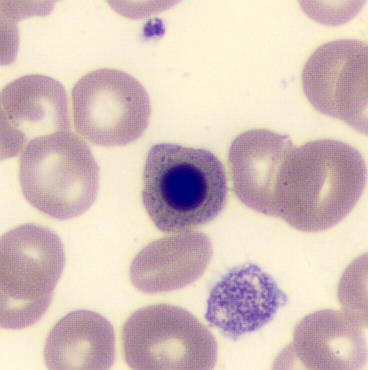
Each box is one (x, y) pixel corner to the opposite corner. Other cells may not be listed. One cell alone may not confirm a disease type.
Stained blood film.
Erythroblast: (140, 139) to (228, 234)